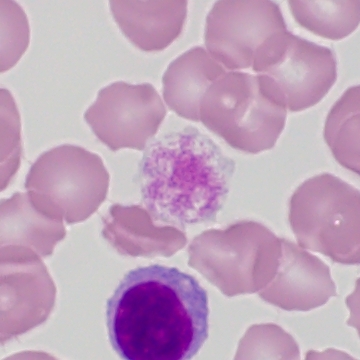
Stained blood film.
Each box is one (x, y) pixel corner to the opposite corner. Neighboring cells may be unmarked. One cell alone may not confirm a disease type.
(96, 256) to (212, 355): lymphocyte
(138, 125) to (234, 226): giant platelet